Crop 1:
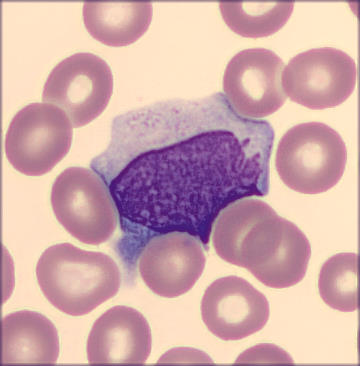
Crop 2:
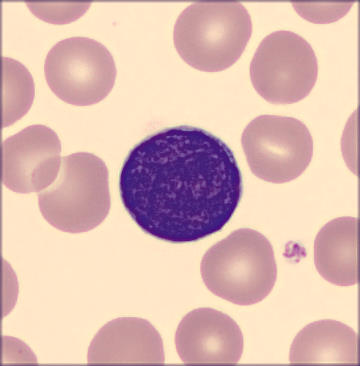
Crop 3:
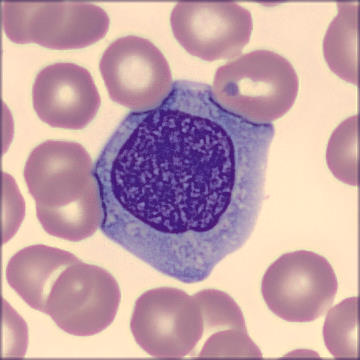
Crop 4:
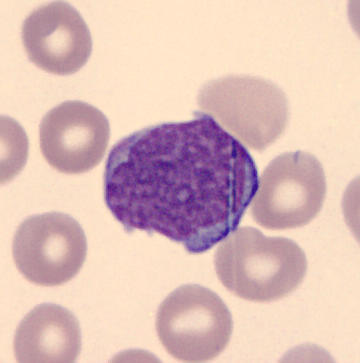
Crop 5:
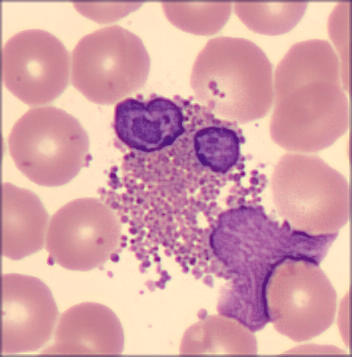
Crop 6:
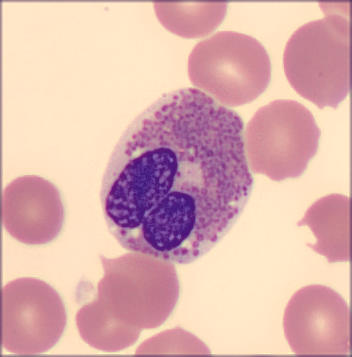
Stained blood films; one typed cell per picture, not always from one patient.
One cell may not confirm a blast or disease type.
Crop 1: hyperbasophilic/activated lymphocyte
Crop 2: lymphocyte
Crop 3: hyperbasophilic/activated lymphocyte
Crop 4: lymphoblast
Crop 5: eosinophil
Crop 6: eosinophil